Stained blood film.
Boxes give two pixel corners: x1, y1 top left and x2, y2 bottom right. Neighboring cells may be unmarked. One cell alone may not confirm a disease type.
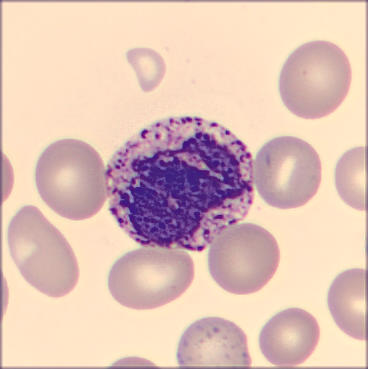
Basophil: x1=101 y1=113 x2=255 y2=255